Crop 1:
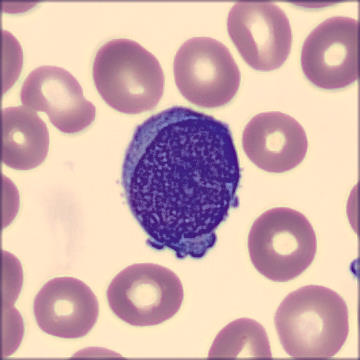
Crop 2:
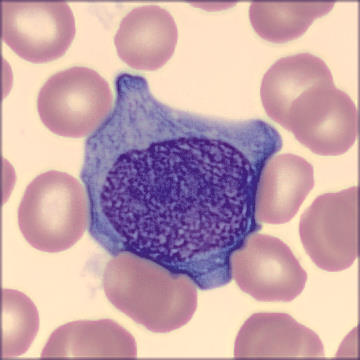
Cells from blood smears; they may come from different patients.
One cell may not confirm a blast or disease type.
Crop 1: acute promyelocytic leukemia (AML-M3) cell
Crop 2: hyperbasophilic/activated lymphocyte